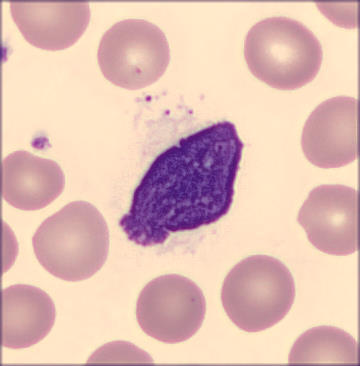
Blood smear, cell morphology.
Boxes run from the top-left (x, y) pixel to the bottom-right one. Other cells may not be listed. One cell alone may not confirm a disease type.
Lysed cell: (119, 118) to (244, 257)